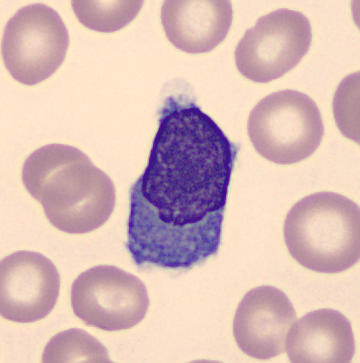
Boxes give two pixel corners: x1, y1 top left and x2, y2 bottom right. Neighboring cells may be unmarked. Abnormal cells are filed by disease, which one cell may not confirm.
Blood smear, cell morphology.
Hyperbasophilic/activated lymphocyte: x1=123 y1=86 x2=239 y2=274